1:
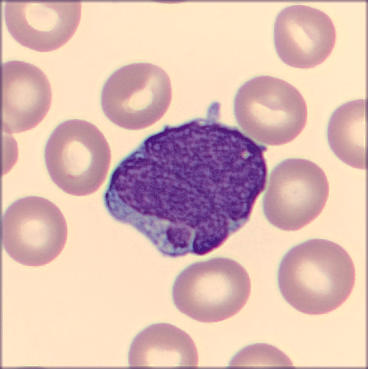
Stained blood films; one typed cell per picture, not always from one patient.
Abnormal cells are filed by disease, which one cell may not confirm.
Lymphoblast.
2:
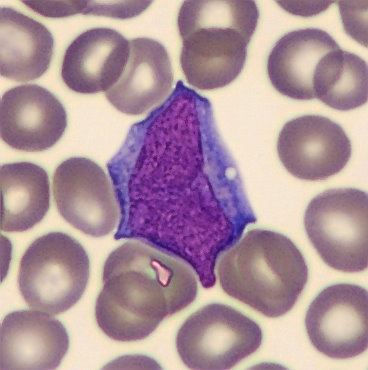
Undifferentiated blast.
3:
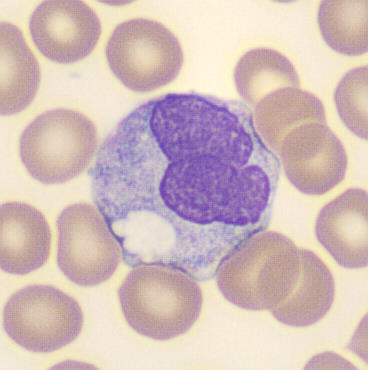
Monocyte.
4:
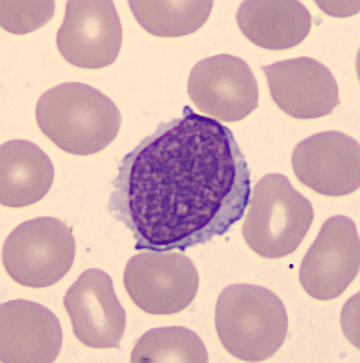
Mantle cell lymphoma cell.